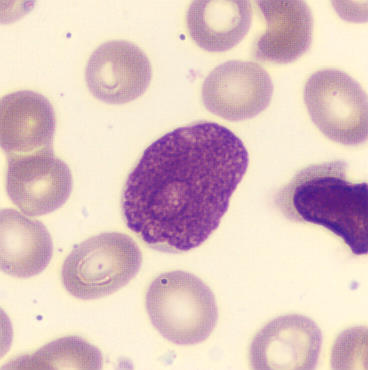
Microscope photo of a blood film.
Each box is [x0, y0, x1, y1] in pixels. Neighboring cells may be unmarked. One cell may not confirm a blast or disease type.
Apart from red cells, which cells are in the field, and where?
Lymphoblast: [117, 118, 253, 257]
Lymphocyte: [282, 149, 368, 248]